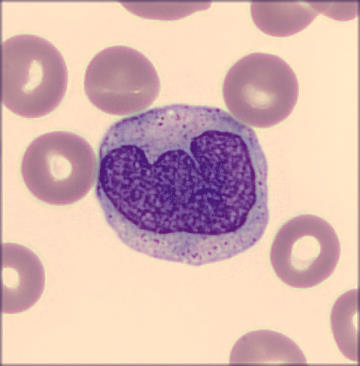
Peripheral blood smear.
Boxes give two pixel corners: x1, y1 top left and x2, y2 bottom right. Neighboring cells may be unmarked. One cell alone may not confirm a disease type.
x1=92 y1=101 x2=272 y2=268: monocyte